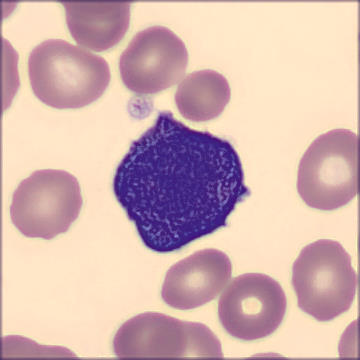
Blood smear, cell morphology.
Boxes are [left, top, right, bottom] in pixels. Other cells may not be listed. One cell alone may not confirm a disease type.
Acute promyelocytic leukemia (AML-M3) cell: [110, 113, 247, 254]